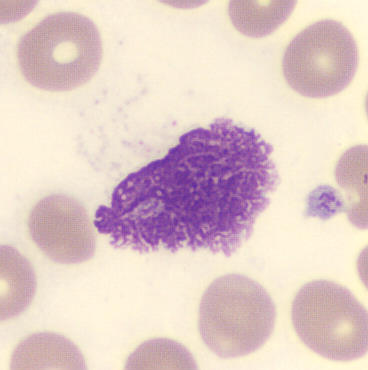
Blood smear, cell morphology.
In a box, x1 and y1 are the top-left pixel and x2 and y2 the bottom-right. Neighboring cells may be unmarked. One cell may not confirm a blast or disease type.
x1=92 y1=117 x2=280 y2=260: lysed cell